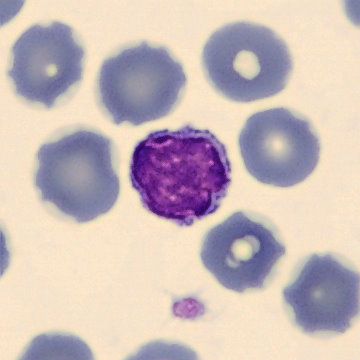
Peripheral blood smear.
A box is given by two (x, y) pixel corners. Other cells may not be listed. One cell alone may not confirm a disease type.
Chronic lymphocytic leukemia cell: (129, 122)-(234, 227)